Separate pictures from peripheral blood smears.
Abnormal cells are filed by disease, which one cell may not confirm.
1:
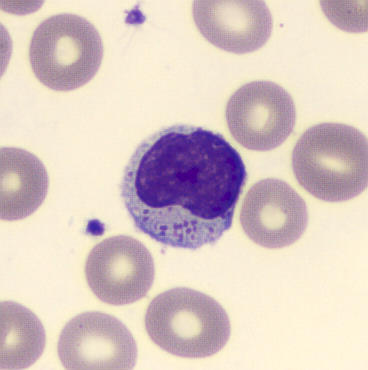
Large granular lymphocyte.
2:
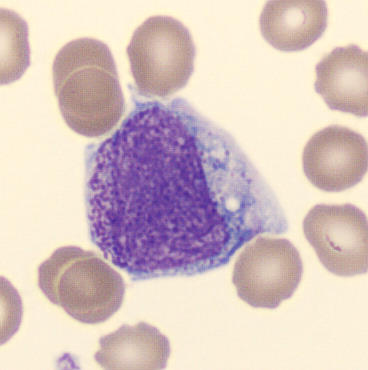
Promyelocyte.
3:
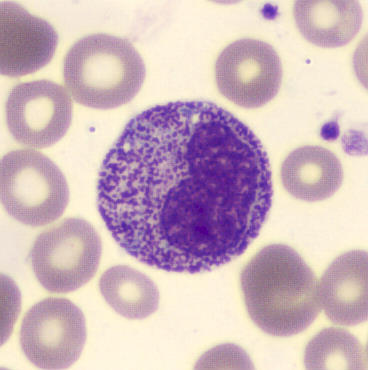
Metamyelocyte.
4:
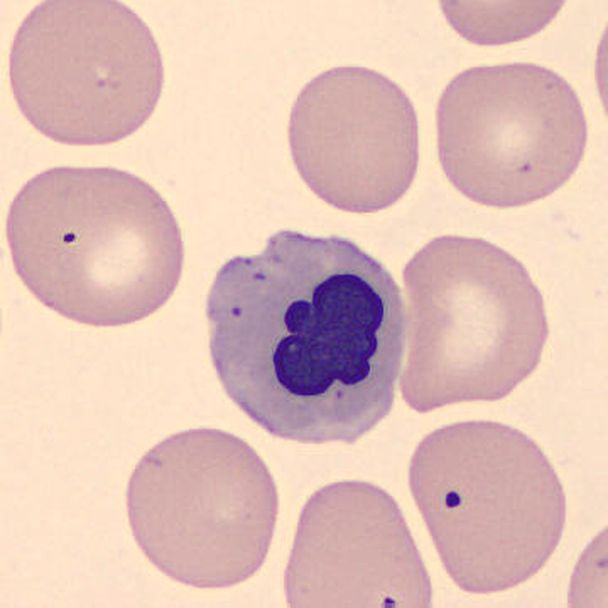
Erythroblast.